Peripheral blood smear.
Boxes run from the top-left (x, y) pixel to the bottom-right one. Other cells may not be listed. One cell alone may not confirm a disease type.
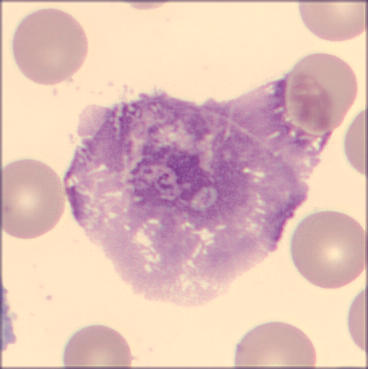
Lysed cell: (61, 82) to (324, 309)